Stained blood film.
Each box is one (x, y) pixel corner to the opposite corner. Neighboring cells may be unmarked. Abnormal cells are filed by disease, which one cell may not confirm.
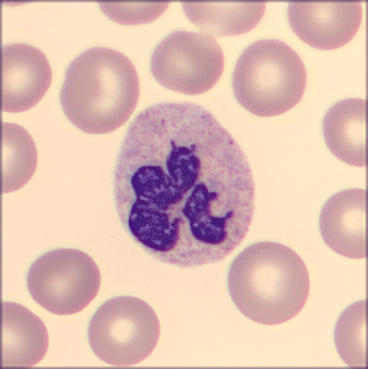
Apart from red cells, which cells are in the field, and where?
Neutrophil: (112, 102) to (256, 269)